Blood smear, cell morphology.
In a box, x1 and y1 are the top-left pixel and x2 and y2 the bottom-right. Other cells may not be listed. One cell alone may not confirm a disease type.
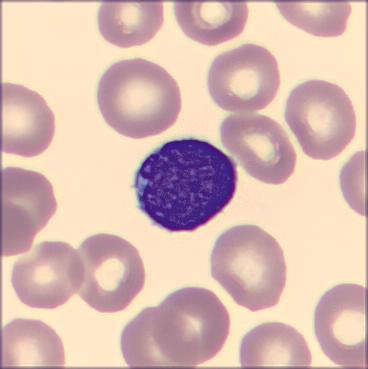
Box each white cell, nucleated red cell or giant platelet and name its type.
Lymphoblast: x1=131 y1=135 x2=237 y2=232